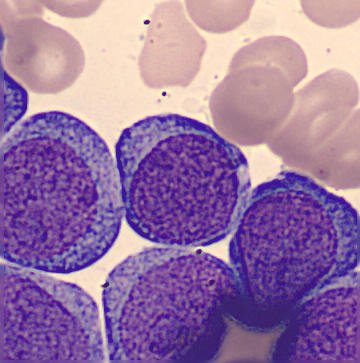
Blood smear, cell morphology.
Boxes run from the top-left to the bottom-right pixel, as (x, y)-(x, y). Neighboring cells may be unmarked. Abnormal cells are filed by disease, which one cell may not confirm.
3 cells are marked: monoblast (3).
Monoblast: (0, 110)-(122, 273)
Monoblast: (113, 111)-(250, 250)
Monoblast: (223, 168)-(360, 359)